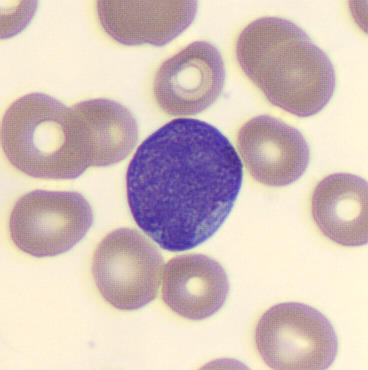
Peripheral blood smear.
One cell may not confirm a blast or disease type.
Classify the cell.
The cell is a myeloblast.